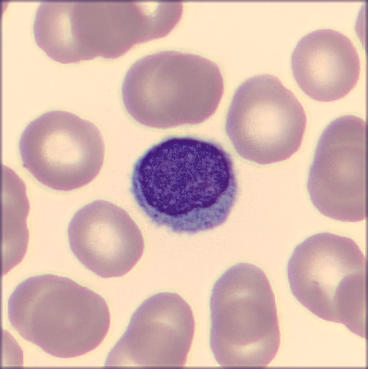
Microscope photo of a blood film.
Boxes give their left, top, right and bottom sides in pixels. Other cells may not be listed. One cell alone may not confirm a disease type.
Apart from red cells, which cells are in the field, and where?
Lymphocyte: left=128, top=133, right=239, bottom=234